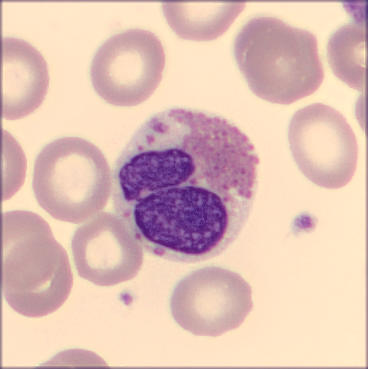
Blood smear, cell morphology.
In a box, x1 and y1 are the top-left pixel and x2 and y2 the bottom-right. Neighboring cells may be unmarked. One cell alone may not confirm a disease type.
Eosinophil: x1=113 y1=106 x2=257 y2=264
Eosinophil: x1=334 y1=1 x2=365 y2=31